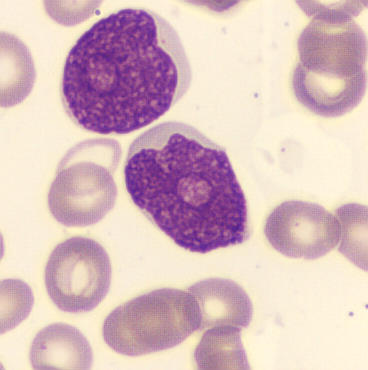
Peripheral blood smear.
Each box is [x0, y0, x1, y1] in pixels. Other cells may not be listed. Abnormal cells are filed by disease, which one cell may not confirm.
Lymphoblast: [57, 6, 191, 137]
Lymphoblast: [123, 119, 251, 257]